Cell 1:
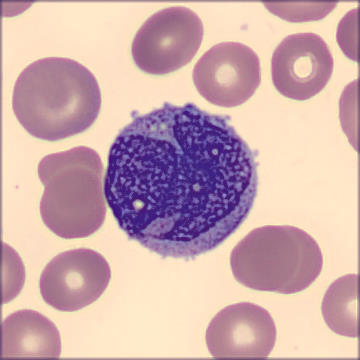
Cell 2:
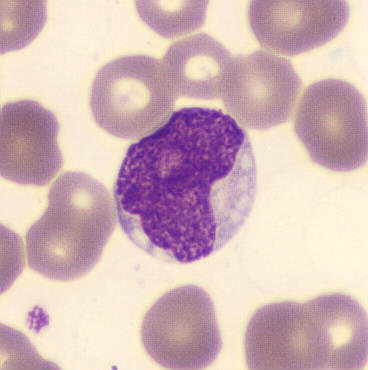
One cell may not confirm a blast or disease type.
Cells from blood smears; they may come from different patients.
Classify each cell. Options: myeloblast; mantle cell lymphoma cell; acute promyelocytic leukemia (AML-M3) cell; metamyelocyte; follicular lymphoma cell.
Cell 1: acute promyelocytic leukemia (AML-M3) cell
Cell 2: myeloblast